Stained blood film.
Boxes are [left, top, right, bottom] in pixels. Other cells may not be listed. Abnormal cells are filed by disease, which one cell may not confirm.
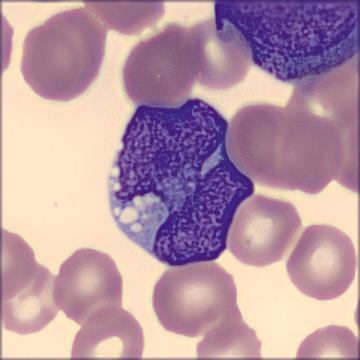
Myeloblast: [102, 96, 253, 267]